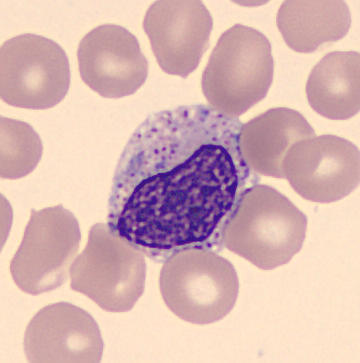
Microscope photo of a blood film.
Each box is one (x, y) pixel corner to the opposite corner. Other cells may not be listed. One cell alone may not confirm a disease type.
Metamyelocyte: (104, 103) to (246, 263)